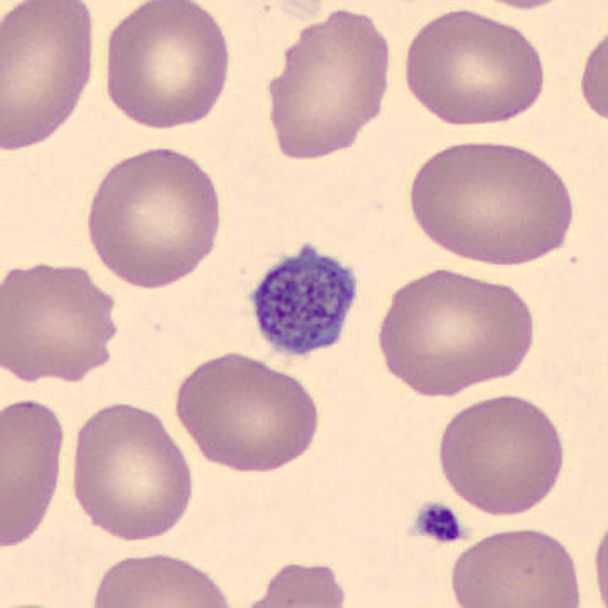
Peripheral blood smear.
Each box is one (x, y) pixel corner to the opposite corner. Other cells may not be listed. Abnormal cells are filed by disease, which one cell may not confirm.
(202, 213) to (374, 377): giant platelet